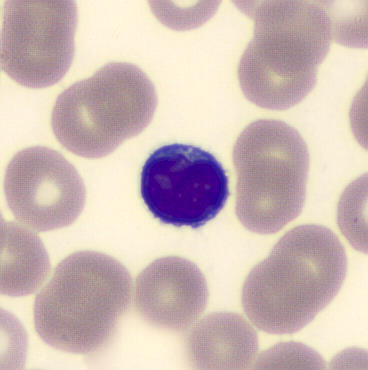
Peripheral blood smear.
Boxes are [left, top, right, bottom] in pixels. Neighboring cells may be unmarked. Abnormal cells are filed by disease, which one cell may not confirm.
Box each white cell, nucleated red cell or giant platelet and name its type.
Lymphocyte: [137, 137, 230, 230]